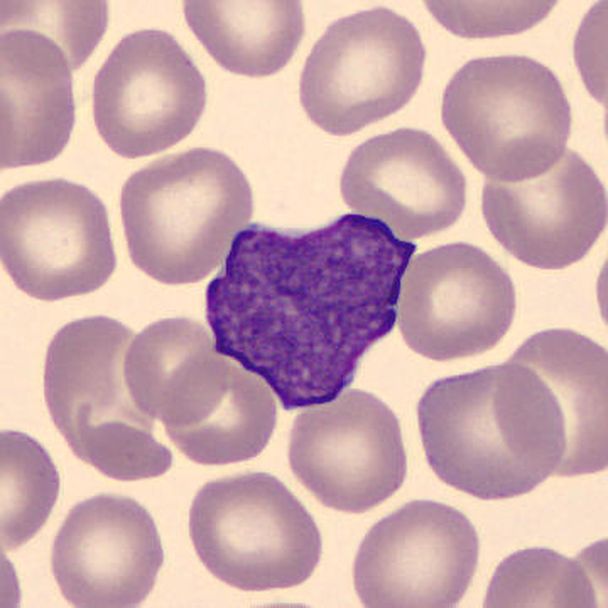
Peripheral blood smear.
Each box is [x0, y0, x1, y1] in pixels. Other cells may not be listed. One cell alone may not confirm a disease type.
Follicular lymphoma cell: [205, 209, 413, 410]